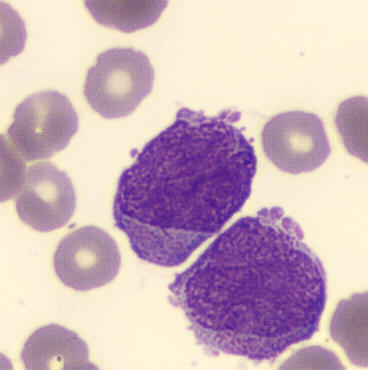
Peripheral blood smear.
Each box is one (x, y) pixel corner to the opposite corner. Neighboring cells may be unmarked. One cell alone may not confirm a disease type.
Acute promyelocytic leukemia (AML-M3) cell: (111, 107) to (258, 268)
Acute promyelocytic leukemia (AML-M3) cell: (166, 207) to (330, 363)